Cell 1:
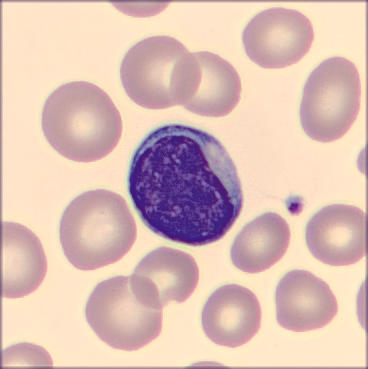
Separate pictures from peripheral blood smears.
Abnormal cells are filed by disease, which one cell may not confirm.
Chronic lymphocytic leukemia cell.
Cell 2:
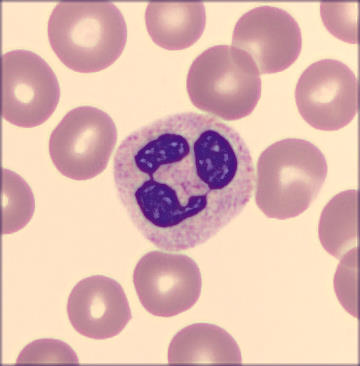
Neutrophil.